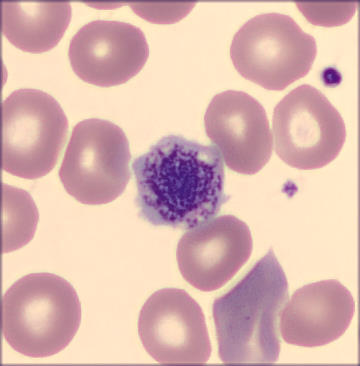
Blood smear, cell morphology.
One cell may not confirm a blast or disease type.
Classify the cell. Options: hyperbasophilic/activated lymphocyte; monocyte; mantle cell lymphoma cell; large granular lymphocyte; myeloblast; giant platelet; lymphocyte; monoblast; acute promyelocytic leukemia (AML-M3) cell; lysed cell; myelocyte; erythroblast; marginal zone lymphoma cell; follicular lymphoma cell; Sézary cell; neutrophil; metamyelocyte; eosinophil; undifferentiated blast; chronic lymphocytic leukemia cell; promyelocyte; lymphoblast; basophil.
This is a giant platelet.